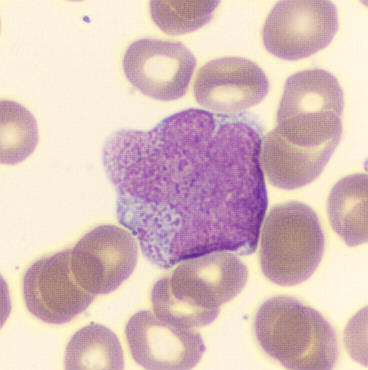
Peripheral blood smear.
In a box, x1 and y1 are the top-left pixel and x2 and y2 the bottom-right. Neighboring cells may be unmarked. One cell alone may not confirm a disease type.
x1=101 y1=105 x2=274 y2=271: acute promyelocytic leukemia (AML-M3) cell